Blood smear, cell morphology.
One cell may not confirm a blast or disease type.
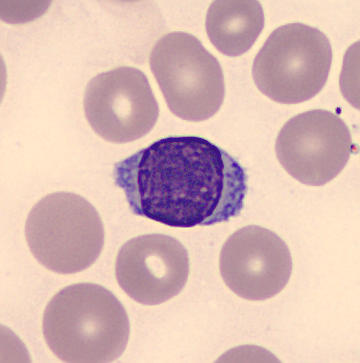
Chronic lymphocytic leukemia cell.